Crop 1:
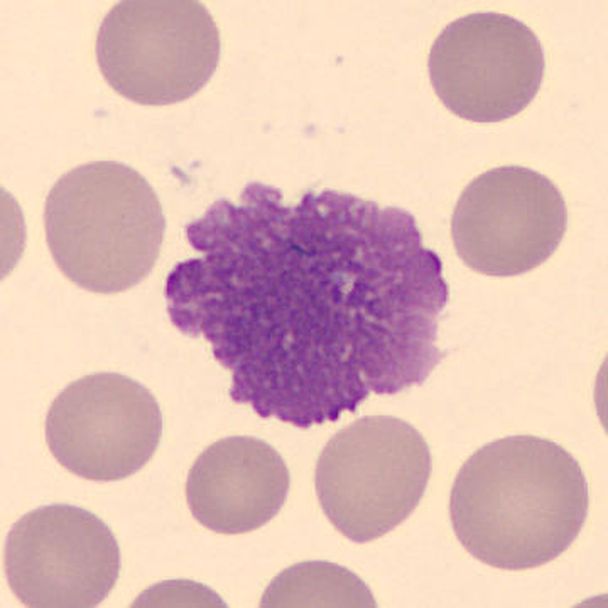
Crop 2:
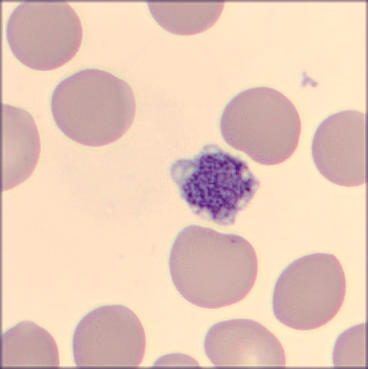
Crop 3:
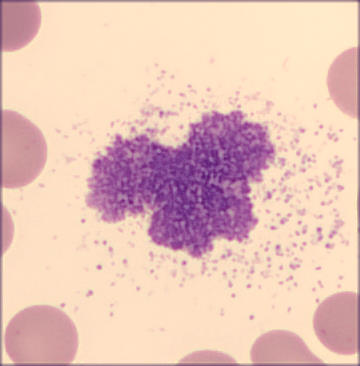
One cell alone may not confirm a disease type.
Separate pictures from peripheral blood smears.
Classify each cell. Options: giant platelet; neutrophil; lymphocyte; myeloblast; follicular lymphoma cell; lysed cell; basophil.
Crop 1: lysed cell
Crop 2: giant platelet
Crop 3: lysed cell